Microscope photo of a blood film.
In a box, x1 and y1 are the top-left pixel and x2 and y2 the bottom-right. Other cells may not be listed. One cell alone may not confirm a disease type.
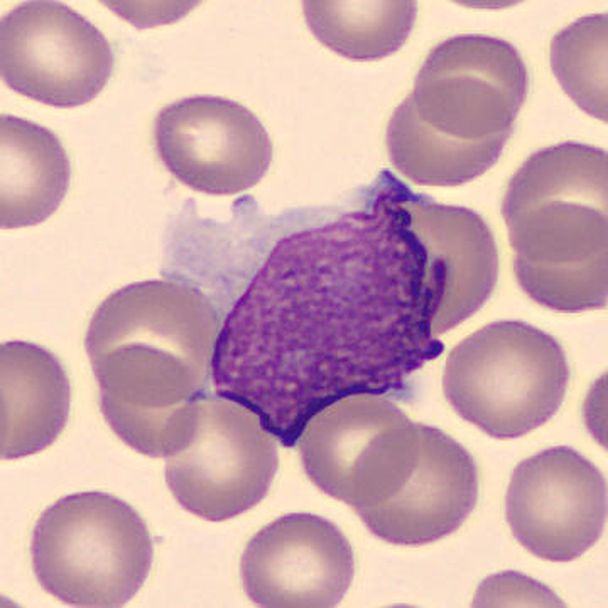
Myeloblast: x1=209 y1=170 x2=493 y2=448